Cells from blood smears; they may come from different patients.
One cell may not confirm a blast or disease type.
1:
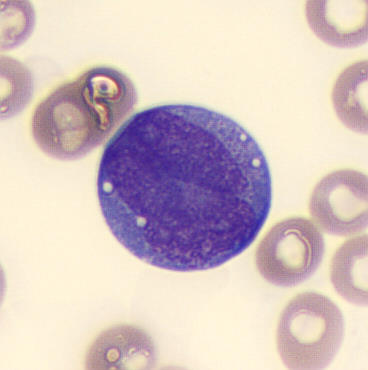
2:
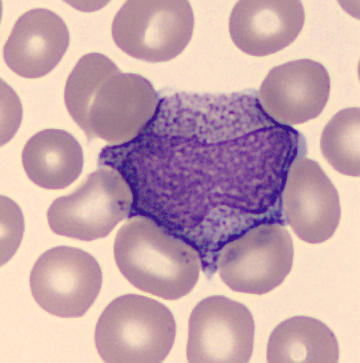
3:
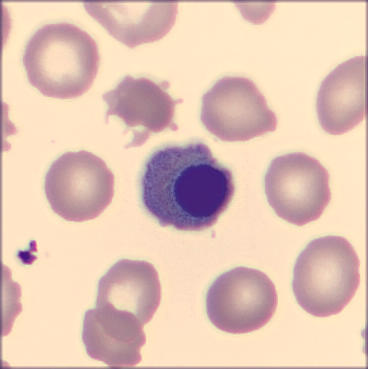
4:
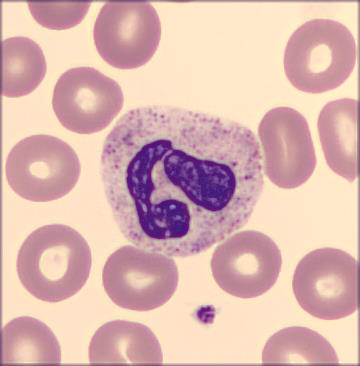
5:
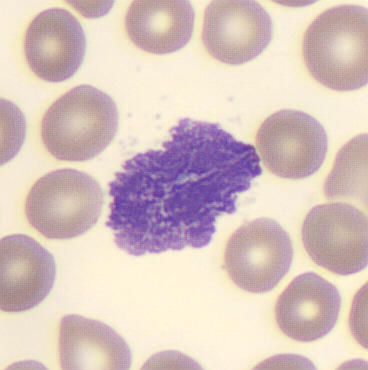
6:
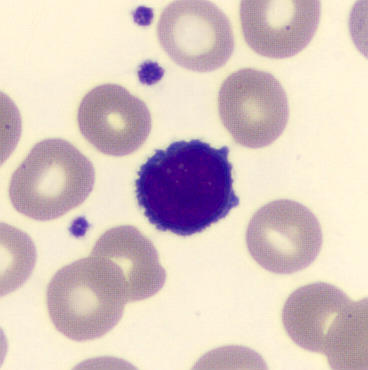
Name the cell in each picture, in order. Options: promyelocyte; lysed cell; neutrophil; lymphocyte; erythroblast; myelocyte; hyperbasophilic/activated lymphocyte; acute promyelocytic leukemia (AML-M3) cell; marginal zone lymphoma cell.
1: acute promyelocytic leukemia (AML-M3) cell
2: promyelocyte
3: erythroblast
4: neutrophil
5: lysed cell
6: lymphocyte